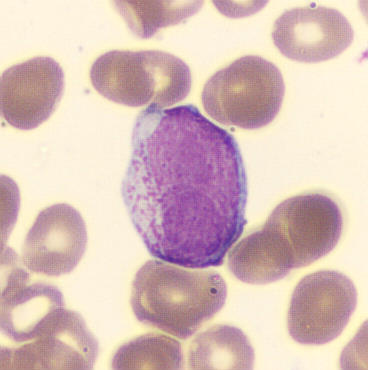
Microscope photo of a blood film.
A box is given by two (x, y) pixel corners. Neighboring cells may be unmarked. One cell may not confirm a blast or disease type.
(119, 103)-(253, 270): acute promyelocytic leukemia (AML-M3) cell